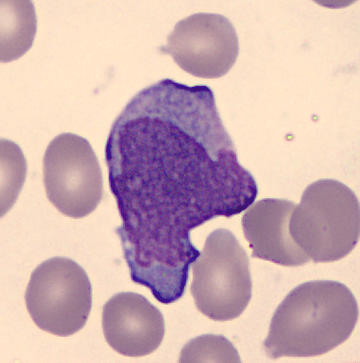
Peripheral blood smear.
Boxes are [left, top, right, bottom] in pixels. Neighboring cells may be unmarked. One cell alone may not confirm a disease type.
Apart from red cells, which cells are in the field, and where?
Myeloblast: [102, 78, 255, 305]